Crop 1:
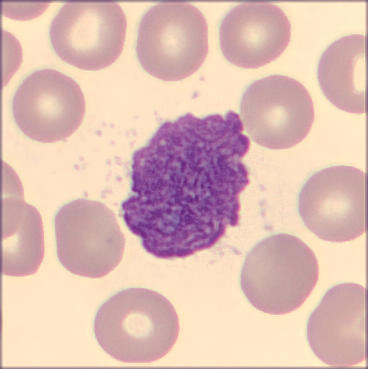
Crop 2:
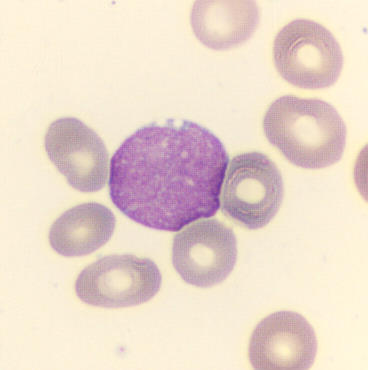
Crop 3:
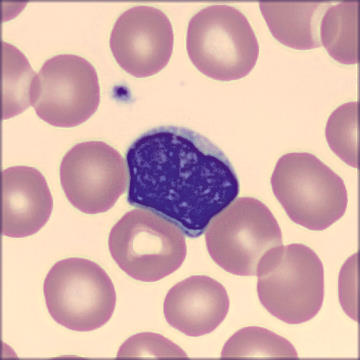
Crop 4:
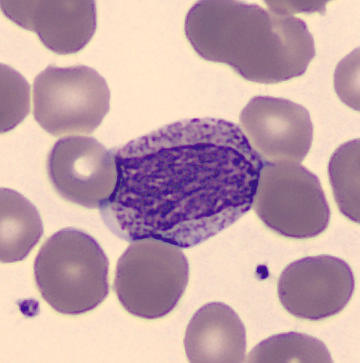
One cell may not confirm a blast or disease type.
Stained blood films; one typed cell per picture, not always from one patient.
Crop 1: lysed cell
Crop 2: lymphoblast
Crop 3: chronic lymphocytic leukemia cell
Crop 4: myelocyte